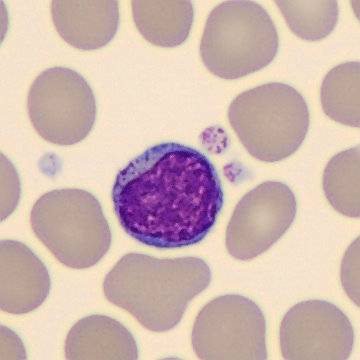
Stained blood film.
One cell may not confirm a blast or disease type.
This is a chronic lymphocytic leukemia cell.